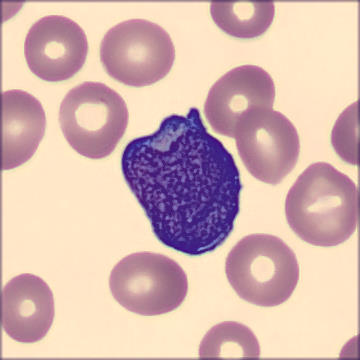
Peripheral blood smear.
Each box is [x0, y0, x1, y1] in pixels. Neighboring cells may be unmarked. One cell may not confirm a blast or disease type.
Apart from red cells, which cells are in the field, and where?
Acute promyelocytic leukemia (AML-M3) cell: [120, 108, 245, 257]